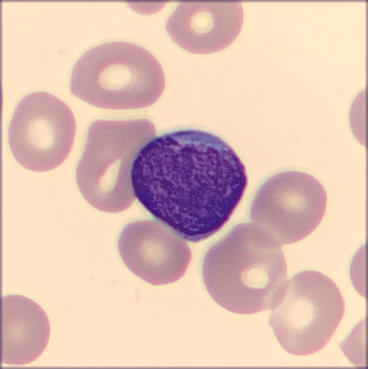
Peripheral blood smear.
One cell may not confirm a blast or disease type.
Lymphoblast.